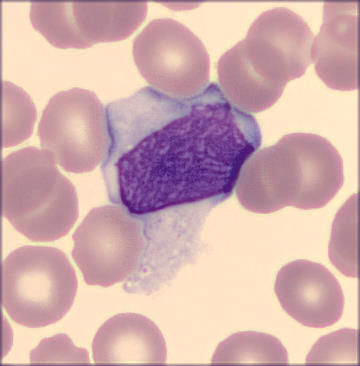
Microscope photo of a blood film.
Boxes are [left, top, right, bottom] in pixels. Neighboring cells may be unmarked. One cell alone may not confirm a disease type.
[99, 81, 259, 293]: hyperbasophilic/activated lymphocyte